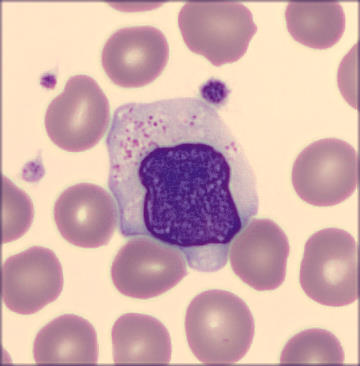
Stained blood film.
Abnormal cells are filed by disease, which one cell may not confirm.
The cell is a large granular lymphocyte.